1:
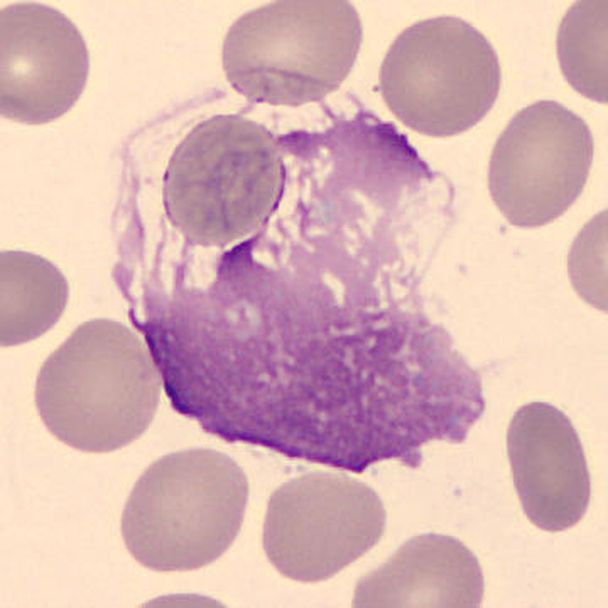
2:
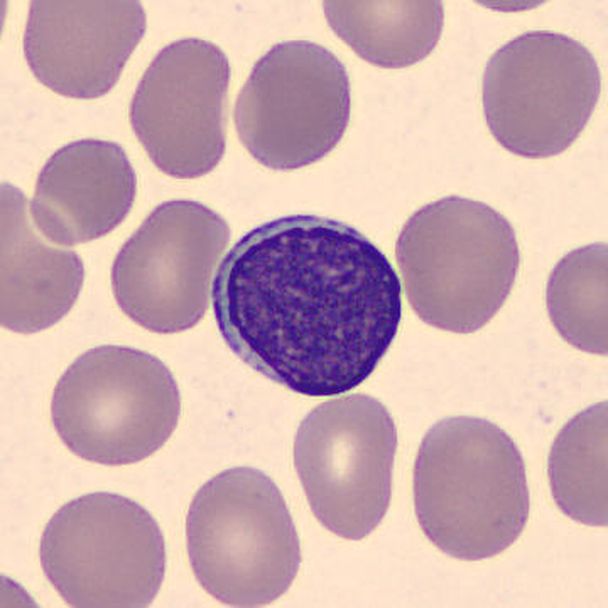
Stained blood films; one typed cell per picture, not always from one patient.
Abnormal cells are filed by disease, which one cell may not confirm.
1: lysed cell
2: lymphocyte